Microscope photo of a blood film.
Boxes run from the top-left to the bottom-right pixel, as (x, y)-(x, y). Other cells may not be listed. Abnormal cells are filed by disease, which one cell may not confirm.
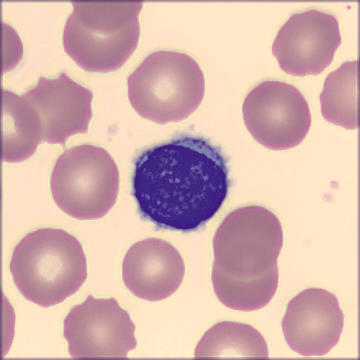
Chronic lymphocytic leukemia cell: (130, 131)-(231, 233)